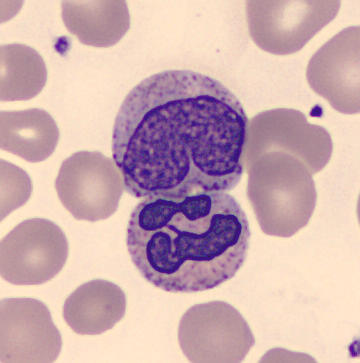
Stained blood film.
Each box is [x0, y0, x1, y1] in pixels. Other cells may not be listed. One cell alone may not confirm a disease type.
Metamyelocyte: [110, 66, 248, 204]